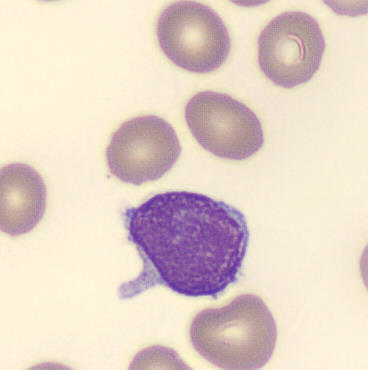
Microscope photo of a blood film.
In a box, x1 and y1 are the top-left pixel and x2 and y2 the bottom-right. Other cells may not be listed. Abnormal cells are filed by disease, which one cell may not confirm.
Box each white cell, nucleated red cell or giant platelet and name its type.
Undifferentiated blast: x1=120 y1=188 x2=252 y2=299